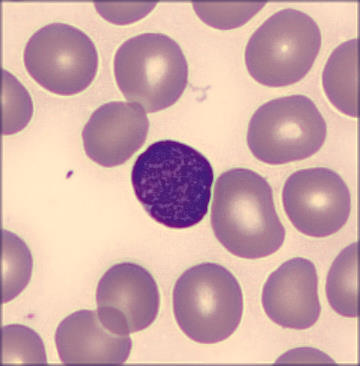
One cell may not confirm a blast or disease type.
Peripheral blood smear.
Follicular lymphoma cell.